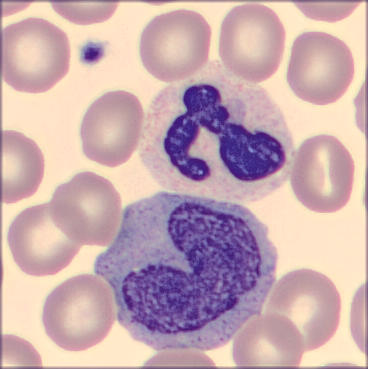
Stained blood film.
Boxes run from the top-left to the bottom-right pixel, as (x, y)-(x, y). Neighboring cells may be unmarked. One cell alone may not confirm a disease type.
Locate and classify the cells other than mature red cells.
Monocyte: (93, 188)-(278, 353)
Neutrophil: (136, 73)-(295, 205)